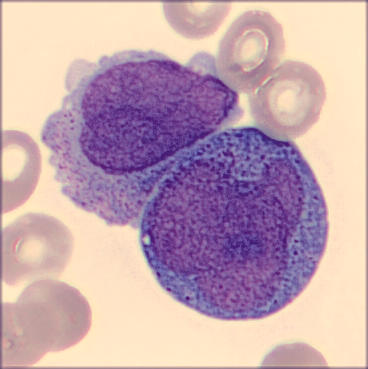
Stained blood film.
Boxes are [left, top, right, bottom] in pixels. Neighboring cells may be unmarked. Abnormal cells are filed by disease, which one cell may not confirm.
Monoblast: [42, 48, 238, 225]
Monoblast: [140, 125, 327, 321]